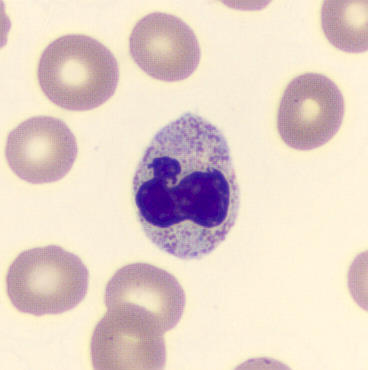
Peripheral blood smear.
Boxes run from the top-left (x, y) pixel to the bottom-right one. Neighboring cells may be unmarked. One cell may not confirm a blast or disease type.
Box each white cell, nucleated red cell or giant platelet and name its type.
Neutrophil: (130, 111) to (243, 262)